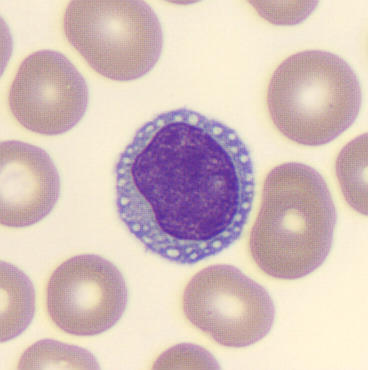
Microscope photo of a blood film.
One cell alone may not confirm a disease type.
Marginal zone lymphoma cell.